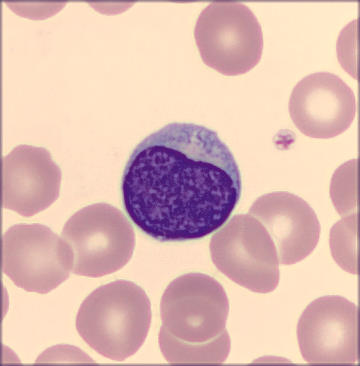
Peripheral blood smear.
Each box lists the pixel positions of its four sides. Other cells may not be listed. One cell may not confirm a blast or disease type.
Lymphocyte: left=119, top=120, right=243, bottom=242